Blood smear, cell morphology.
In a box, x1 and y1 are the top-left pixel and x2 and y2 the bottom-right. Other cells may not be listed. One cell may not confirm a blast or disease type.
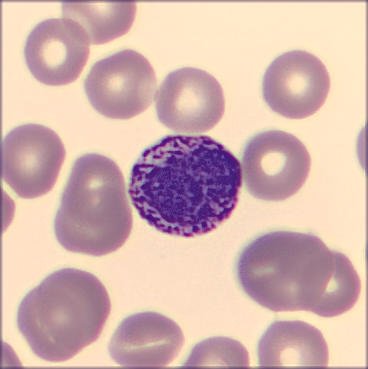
x1=127 y1=133 x2=242 y2=239: basophil